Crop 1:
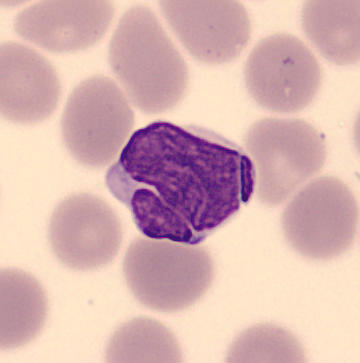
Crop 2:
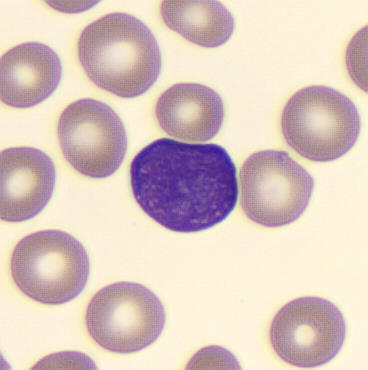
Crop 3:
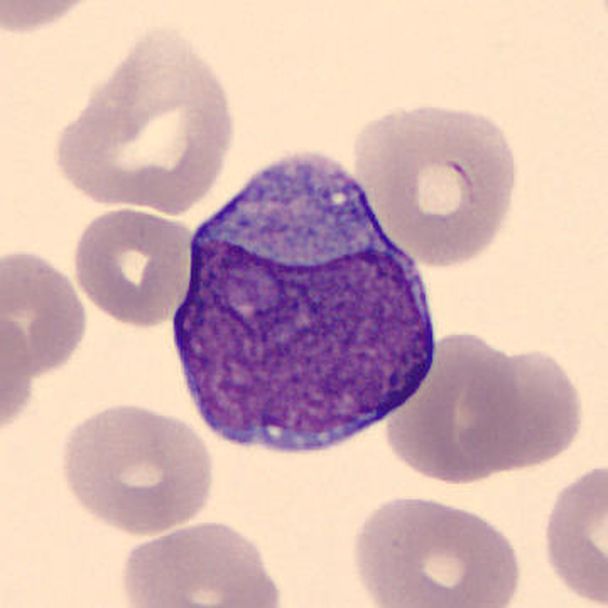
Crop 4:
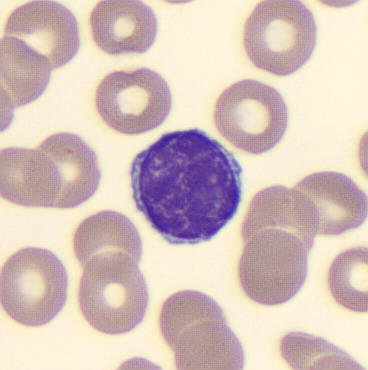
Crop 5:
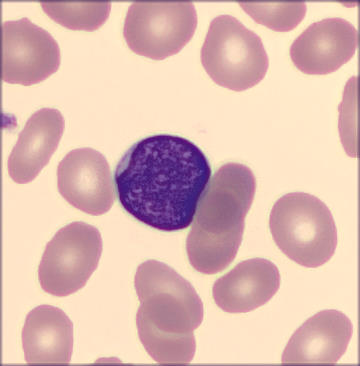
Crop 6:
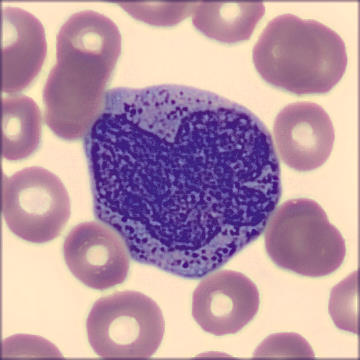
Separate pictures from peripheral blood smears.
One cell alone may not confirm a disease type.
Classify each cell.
Crop 1: Sézary cell
Crop 2: lymphoblast
Crop 3: myeloblast
Crop 4: chronic lymphocytic leukemia cell
Crop 5: lymphoblast
Crop 6: acute promyelocytic leukemia (AML-M3) cell